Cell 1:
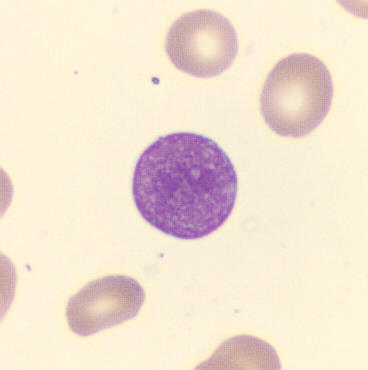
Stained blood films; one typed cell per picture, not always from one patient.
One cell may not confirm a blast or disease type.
Lymphoblast.
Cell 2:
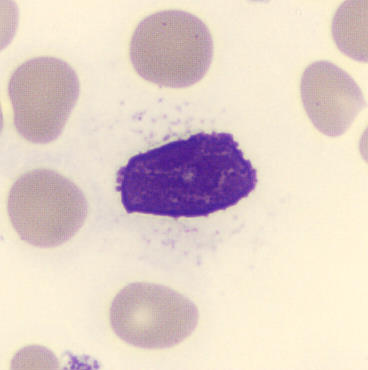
Lysed cell.